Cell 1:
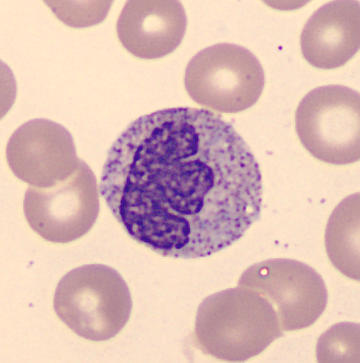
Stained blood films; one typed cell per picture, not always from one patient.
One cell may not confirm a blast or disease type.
Metamyelocyte.
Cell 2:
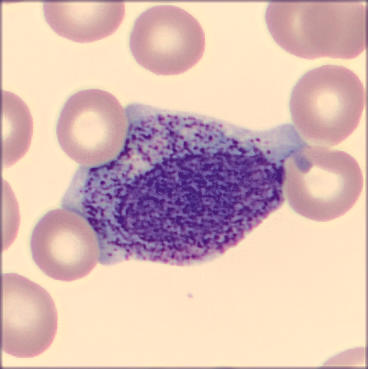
Promyelocyte.
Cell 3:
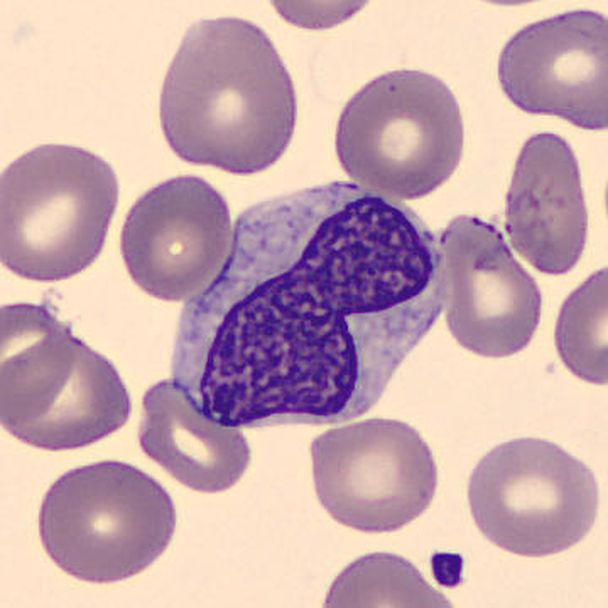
Metamyelocyte.
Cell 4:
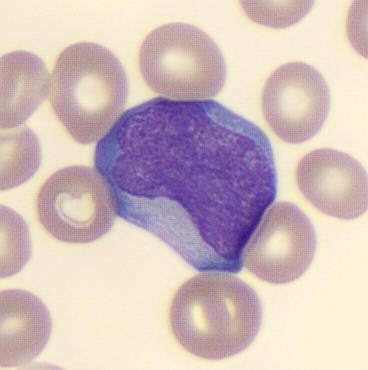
Undifferentiated blast.